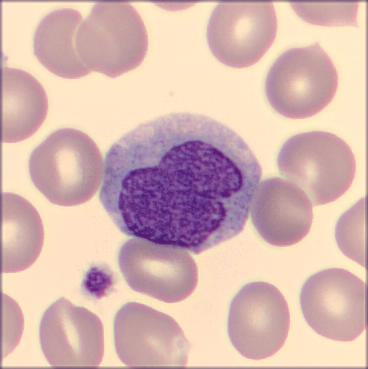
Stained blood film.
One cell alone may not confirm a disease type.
Monocyte.